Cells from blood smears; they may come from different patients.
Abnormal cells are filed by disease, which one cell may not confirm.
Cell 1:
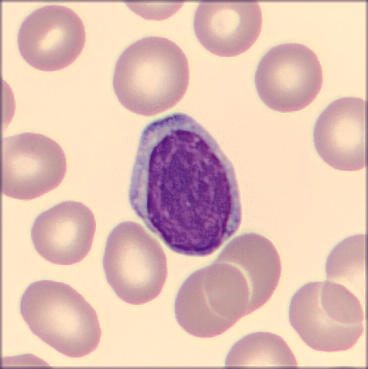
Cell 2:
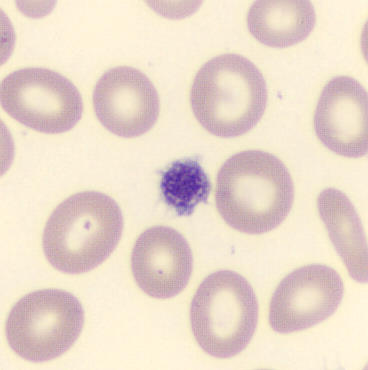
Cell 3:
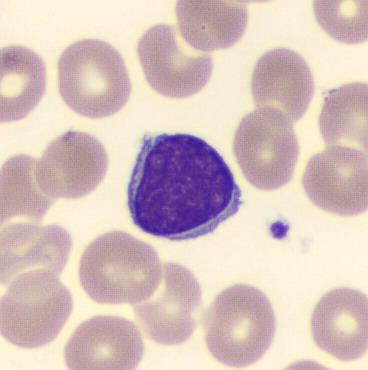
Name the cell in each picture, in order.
Cell 1: lymphocyte
Cell 2: giant platelet
Cell 3: marginal zone lymphoma cell